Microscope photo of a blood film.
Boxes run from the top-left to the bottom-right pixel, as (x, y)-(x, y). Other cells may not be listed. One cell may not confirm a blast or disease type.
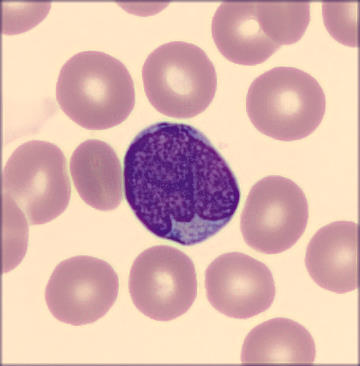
Follicular lymphoma cell: (121, 120)-(240, 246)